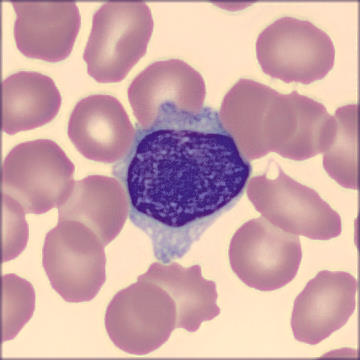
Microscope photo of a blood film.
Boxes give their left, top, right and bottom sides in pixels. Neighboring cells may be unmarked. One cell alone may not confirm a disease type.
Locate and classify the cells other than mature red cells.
Chronic lymphocytic leukemia cell: left=123, top=102, right=252, bottom=262